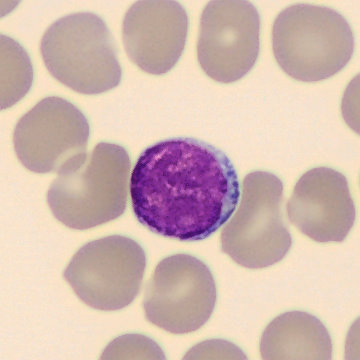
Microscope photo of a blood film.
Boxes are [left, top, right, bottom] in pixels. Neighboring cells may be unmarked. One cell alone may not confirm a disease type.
[129, 131, 240, 243]: chronic lymphocytic leukemia cell